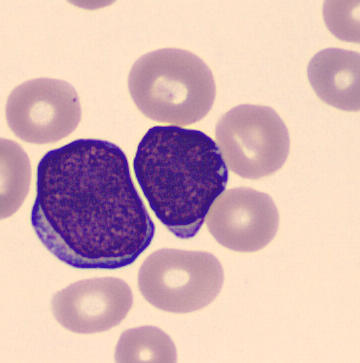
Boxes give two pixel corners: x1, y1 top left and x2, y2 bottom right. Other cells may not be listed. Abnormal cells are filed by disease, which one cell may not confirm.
Stained blood film.
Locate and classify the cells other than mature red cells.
Lymphoblast: x1=29 y1=137 x2=154 y2=272
Lymphoblast: x1=140 y1=112 x2=235 y2=235